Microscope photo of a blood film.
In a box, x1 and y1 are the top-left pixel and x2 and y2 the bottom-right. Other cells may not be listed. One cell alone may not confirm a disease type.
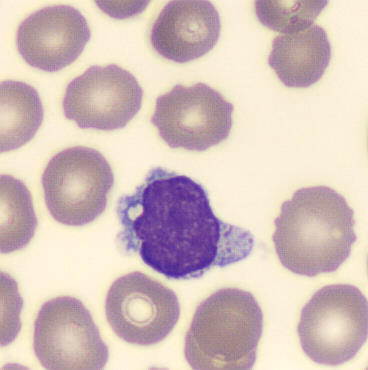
Large granular lymphocyte: x1=115 y1=163 x2=223 y2=282